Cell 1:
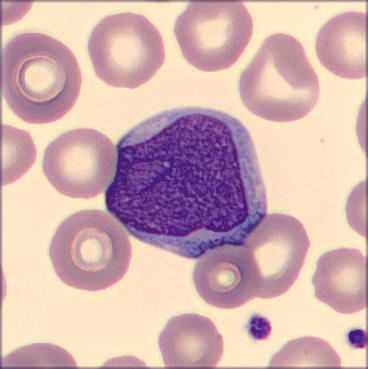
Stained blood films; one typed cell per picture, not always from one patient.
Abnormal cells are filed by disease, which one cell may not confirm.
Myeloblast.
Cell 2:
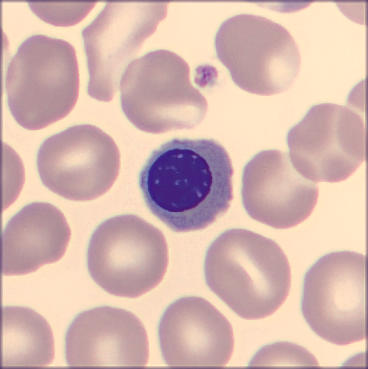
Erythroblast.